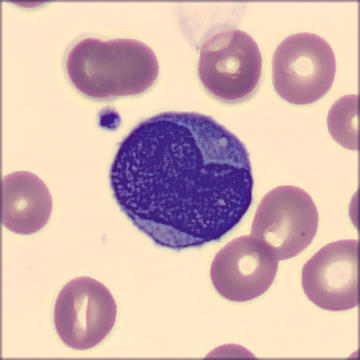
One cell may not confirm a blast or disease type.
Stained blood film.
Acute promyelocytic leukemia (AML-M3) cell.